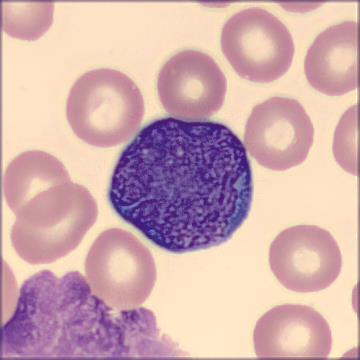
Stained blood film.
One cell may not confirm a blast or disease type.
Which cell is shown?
Undifferentiated blast.